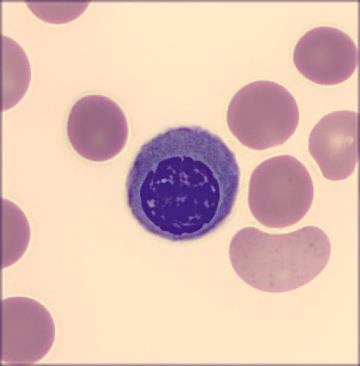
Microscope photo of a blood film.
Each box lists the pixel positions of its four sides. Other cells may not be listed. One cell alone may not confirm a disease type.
Erythroblast: left=124, top=123, right=240, bottom=243